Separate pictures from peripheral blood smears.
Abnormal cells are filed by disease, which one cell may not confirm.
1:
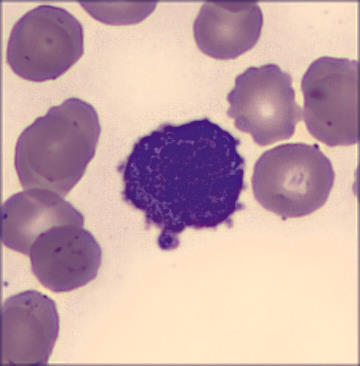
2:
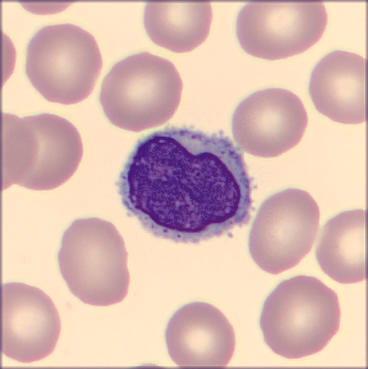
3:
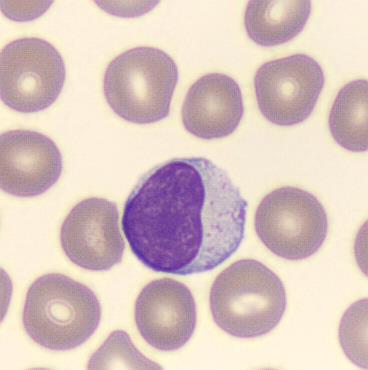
1: acute promyelocytic leukemia (AML-M3) cell
2: lymphocyte
3: large granular lymphocyte